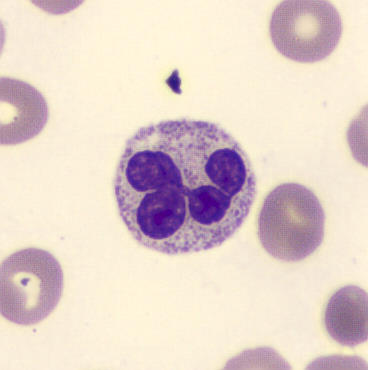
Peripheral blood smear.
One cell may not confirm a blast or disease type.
Neutrophil.